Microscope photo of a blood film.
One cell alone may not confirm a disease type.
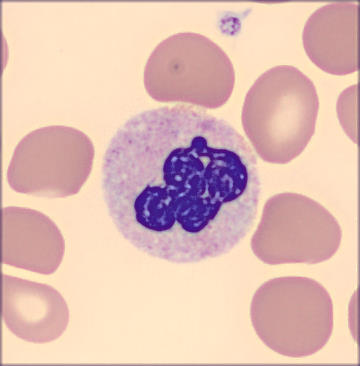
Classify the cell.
Neutrophil.